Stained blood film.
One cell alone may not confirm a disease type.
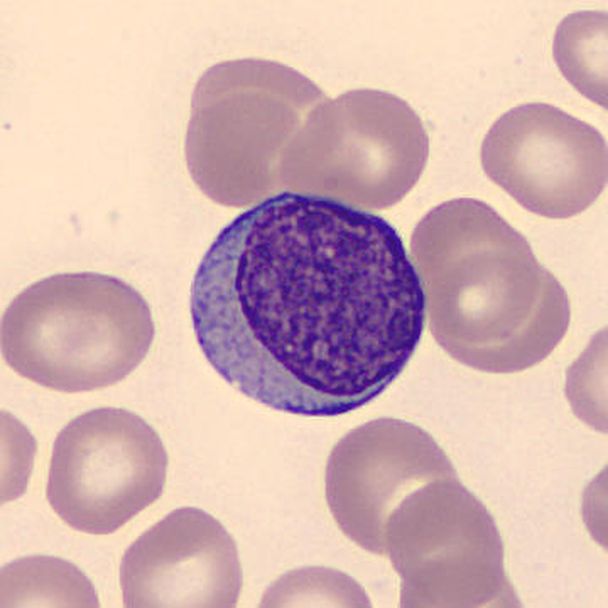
Myeloblast.